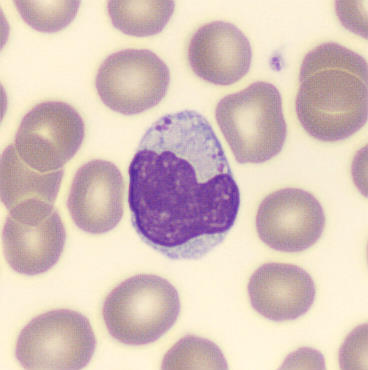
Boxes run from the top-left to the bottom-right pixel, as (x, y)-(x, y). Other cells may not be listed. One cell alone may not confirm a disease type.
Stained blood film.
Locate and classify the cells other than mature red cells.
Large granular lymphocyte: (125, 105)-(242, 262)